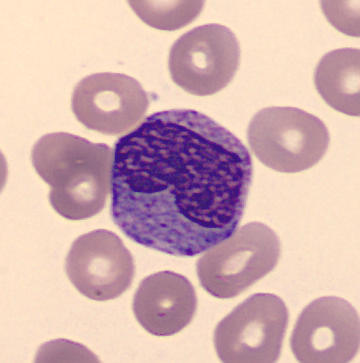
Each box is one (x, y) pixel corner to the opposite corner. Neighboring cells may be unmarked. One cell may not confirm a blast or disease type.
Stained blood film.
(108, 107) to (254, 257): metamyelocyte